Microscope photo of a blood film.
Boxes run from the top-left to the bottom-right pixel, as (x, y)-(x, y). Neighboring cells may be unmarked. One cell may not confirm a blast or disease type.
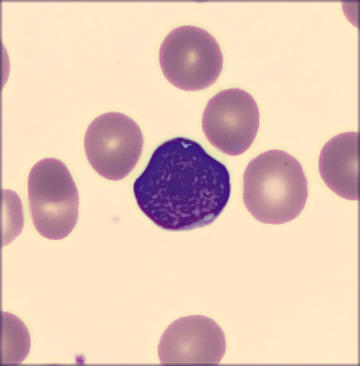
Follicular lymphoma cell: (132, 134)-(232, 232)